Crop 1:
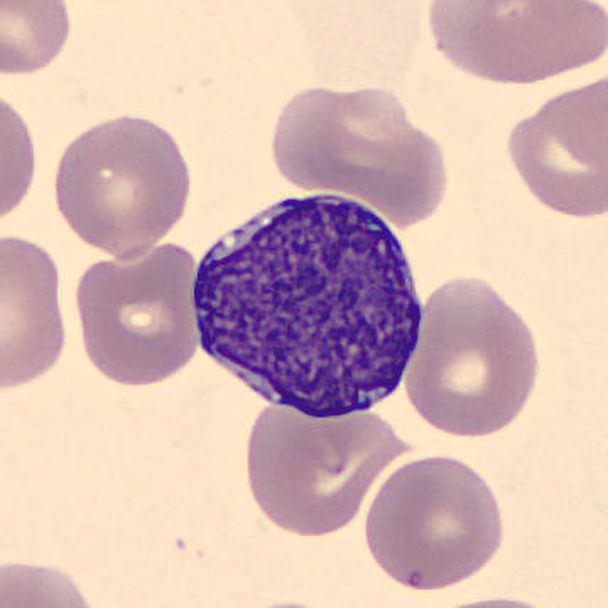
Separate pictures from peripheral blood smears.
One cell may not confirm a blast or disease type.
Lymphocyte.
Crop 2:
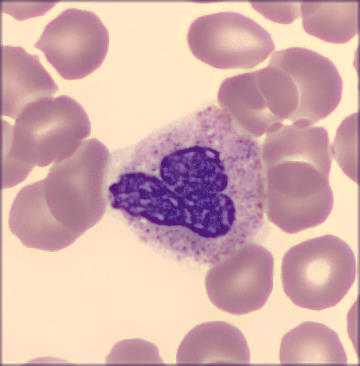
Neutrophil.